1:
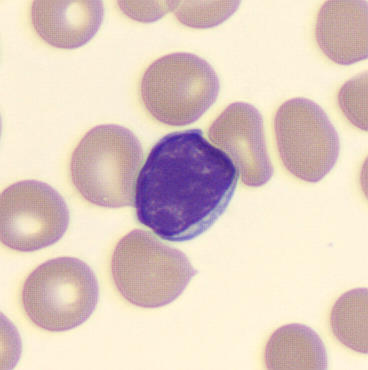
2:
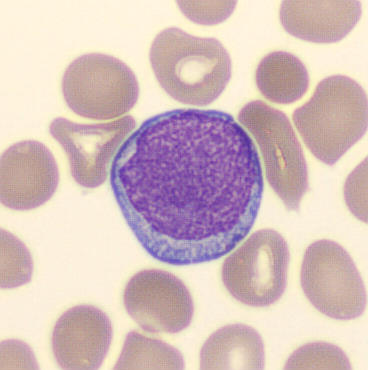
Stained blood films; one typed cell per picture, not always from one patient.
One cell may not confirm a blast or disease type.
1: chronic lymphocytic leukemia cell
2: monoblast